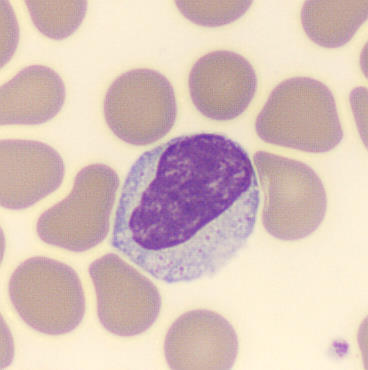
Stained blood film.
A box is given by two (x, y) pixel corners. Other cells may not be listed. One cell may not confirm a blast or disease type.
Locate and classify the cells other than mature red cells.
Large granular lymphocyte: (110, 130)-(263, 287)